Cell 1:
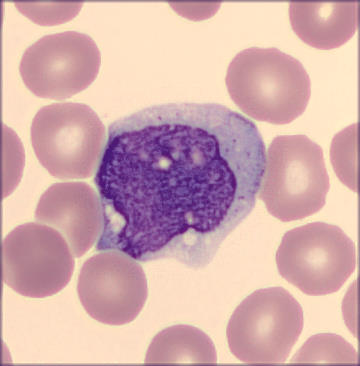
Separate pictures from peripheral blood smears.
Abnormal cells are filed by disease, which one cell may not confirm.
Monocyte.
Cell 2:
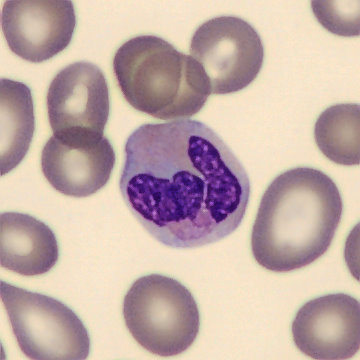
Neutrophil.